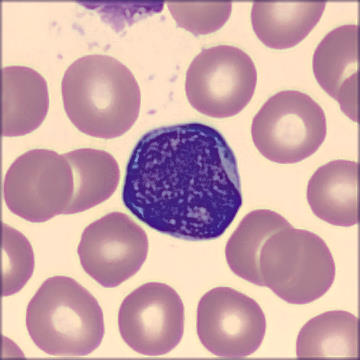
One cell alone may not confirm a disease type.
Stained blood film.
Cell type: chronic lymphocytic leukemia cell.